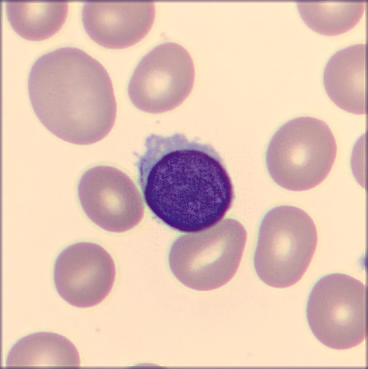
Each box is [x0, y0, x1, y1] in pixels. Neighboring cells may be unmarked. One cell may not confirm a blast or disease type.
Stained blood film.
[137, 131, 234, 232]: lymphocyte